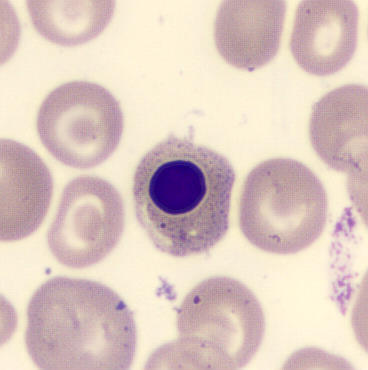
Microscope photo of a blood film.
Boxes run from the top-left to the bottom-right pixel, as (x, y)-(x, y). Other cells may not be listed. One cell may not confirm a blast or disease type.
(132, 136)-(235, 259): erythroblast